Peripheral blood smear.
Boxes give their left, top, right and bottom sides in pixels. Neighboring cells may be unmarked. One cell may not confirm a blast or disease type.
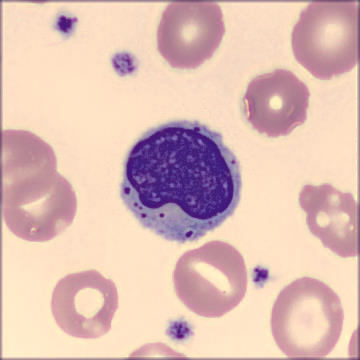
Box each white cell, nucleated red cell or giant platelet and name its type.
Large granular lymphocyte: left=120, top=117, right=243, bottom=244